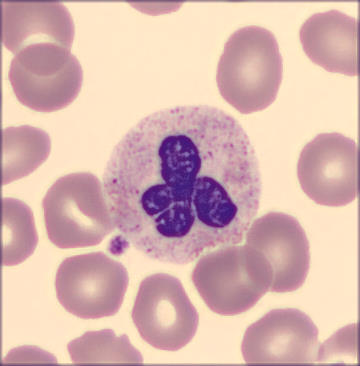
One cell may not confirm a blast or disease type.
Blood smear, cell morphology.
Neutrophil.